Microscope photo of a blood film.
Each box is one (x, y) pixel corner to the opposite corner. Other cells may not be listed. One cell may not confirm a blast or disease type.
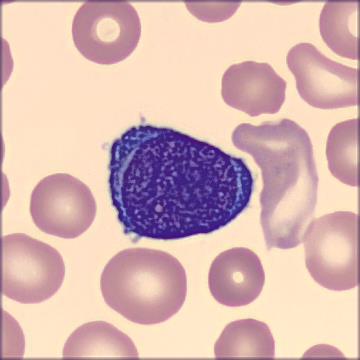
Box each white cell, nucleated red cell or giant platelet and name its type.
Lymphoblast: (104, 121) to (254, 243)